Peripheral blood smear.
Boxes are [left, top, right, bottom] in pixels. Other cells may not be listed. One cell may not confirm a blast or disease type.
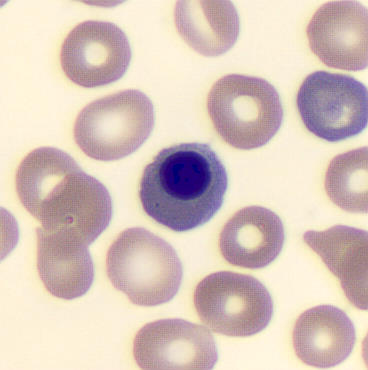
[137, 138, 231, 231]: erythroblast